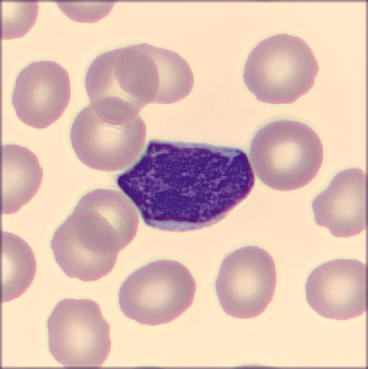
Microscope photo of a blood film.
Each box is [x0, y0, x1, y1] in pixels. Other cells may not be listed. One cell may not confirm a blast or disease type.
[117, 135, 255, 233]: chronic lymphocytic leukemia cell